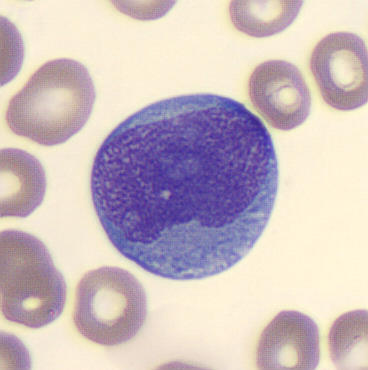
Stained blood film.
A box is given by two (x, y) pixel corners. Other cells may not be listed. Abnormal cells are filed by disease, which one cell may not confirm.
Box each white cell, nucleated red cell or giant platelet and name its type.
Monoblast: (87, 88)-(284, 282)